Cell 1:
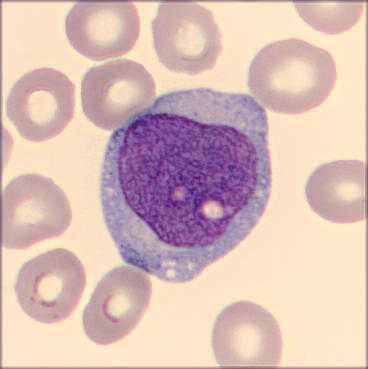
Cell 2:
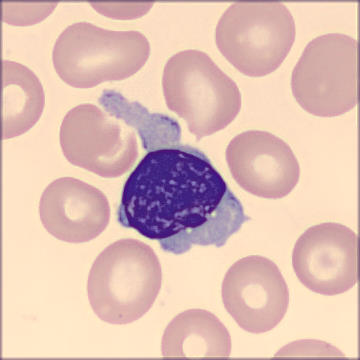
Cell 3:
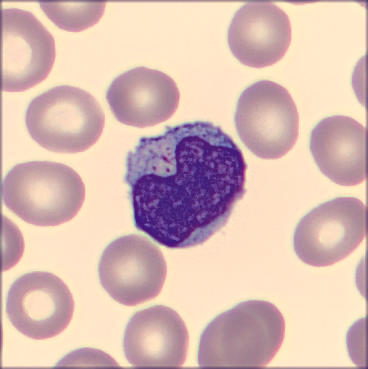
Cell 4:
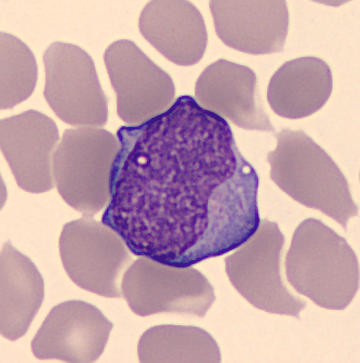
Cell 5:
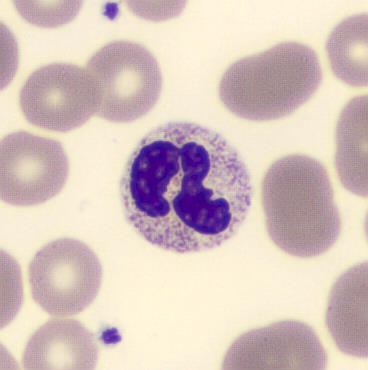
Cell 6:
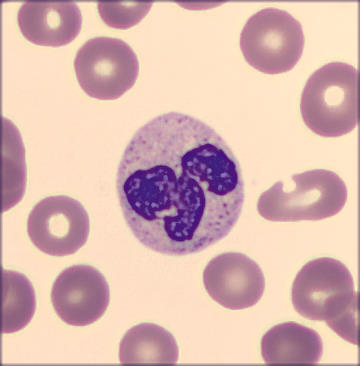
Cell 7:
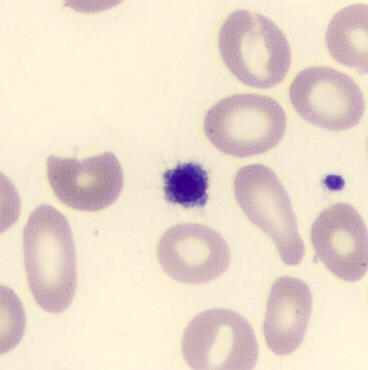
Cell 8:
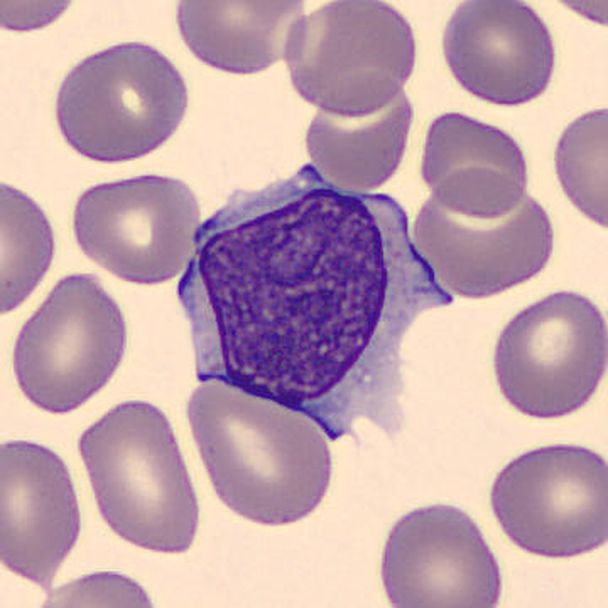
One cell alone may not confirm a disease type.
Cells from blood smears; they may come from different patients.
Cell 1: monoblast
Cell 2: large granular lymphocyte
Cell 3: large granular lymphocyte
Cell 4: hyperbasophilic/activated lymphocyte
Cell 5: neutrophil
Cell 6: neutrophil
Cell 7: giant platelet
Cell 8: hyperbasophilic/activated lymphocyte